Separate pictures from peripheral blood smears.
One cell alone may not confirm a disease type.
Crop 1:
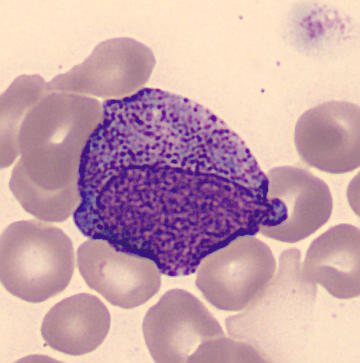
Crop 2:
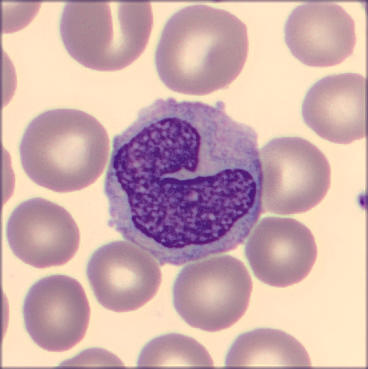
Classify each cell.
Crop 1: promyelocyte
Crop 2: monocyte